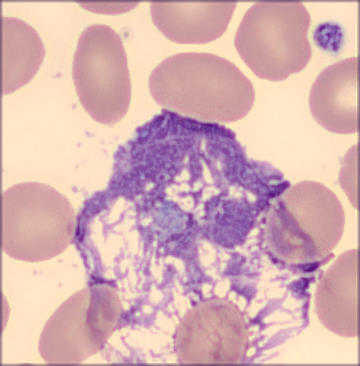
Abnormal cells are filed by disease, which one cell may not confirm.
Blood smear, cell morphology.
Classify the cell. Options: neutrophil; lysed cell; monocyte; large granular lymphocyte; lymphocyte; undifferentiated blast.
Lysed cell.